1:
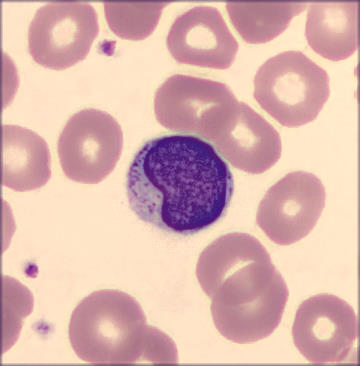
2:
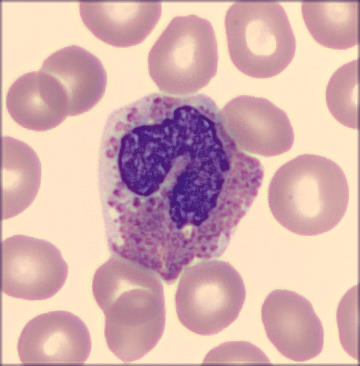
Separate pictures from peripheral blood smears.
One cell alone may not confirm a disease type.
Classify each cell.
1: large granular lymphocyte
2: eosinophil